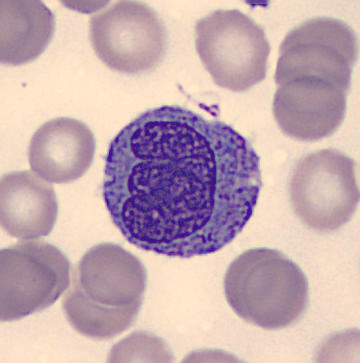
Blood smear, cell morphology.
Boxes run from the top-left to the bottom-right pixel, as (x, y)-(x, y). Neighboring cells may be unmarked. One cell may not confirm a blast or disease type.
Monoblast: (97, 103)-(264, 260)